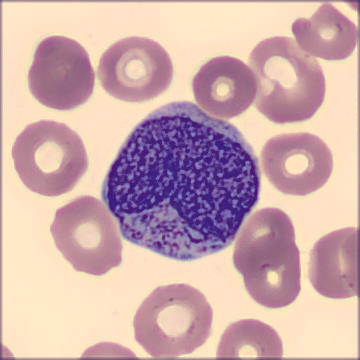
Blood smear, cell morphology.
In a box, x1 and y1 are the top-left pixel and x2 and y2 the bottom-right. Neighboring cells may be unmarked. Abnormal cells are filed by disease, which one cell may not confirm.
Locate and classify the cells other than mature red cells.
Acute promyelocytic leukemia (AML-M3) cell: x1=101 y1=101 x2=261 y2=261